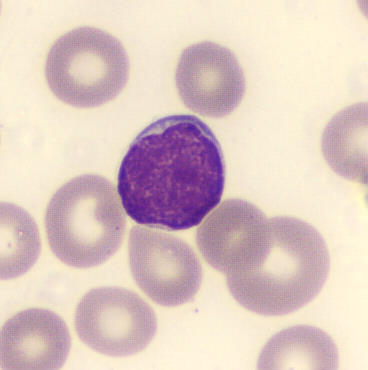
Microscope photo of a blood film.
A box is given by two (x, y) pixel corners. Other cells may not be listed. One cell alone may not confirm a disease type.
(115, 112)-(227, 231): mantle cell lymphoma cell